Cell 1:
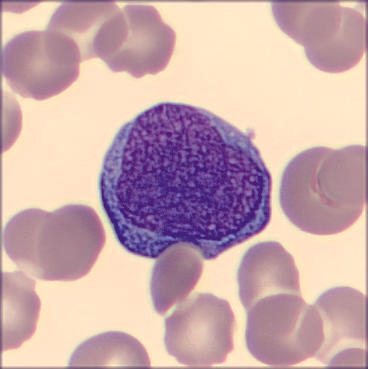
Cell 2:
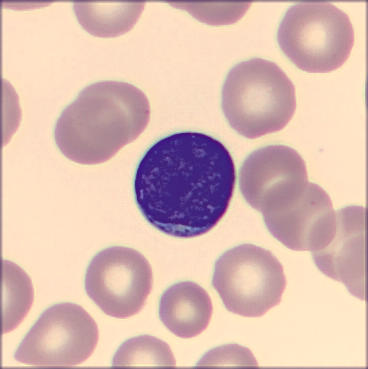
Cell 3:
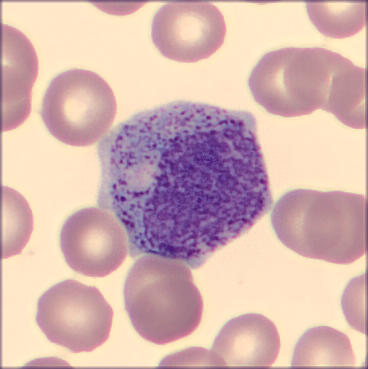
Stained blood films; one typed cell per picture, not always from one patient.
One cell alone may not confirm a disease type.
Cell 1: myeloblast
Cell 2: lymphoblast
Cell 3: promyelocyte